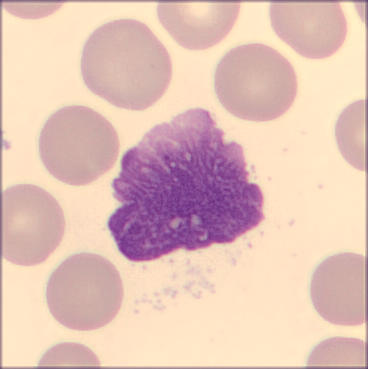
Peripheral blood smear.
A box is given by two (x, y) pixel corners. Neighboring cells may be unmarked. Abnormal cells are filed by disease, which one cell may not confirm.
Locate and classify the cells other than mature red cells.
Lysed cell: (107, 110)-(263, 264)